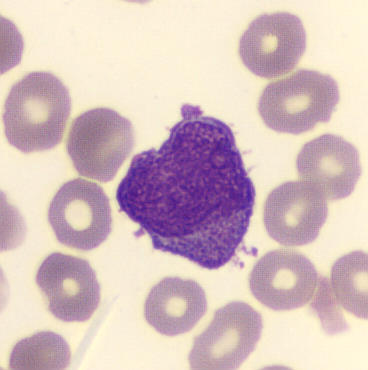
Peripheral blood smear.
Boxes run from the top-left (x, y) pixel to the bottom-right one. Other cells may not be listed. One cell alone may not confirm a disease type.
Acute promyelocytic leukemia (AML-M3) cell: (116, 105) to (259, 270)